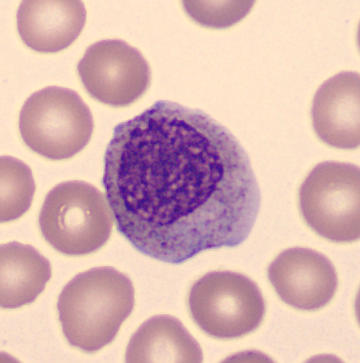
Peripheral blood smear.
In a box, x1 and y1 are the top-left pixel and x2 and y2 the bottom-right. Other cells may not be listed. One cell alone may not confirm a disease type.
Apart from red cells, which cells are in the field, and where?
Myelocyte: x1=100 y1=99 x2=261 y2=265